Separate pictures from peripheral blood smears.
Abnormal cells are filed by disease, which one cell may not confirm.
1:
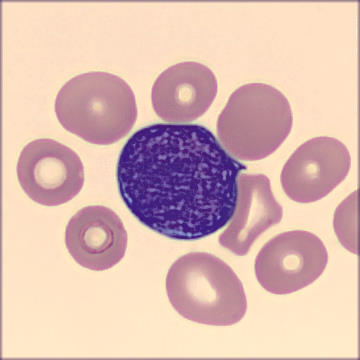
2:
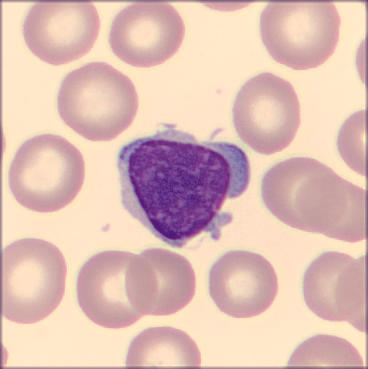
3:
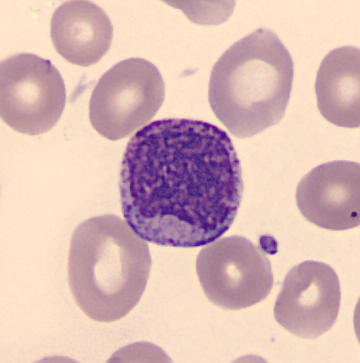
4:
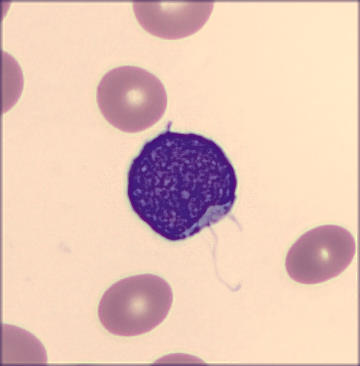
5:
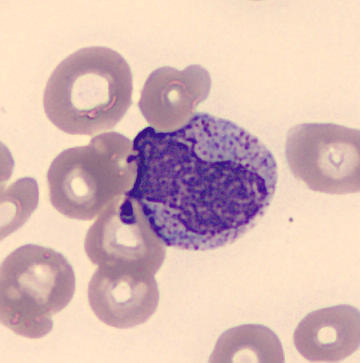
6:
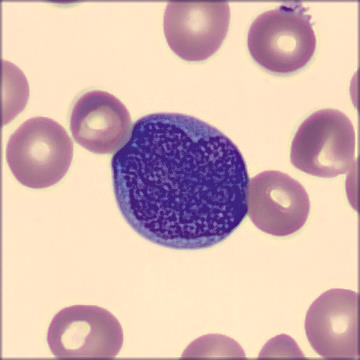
1: lymphoblast
2: lymphocyte
3: myelocyte
4: lymphoblast
5: metamyelocyte
6: acute promyelocytic leukemia (AML-M3) cell